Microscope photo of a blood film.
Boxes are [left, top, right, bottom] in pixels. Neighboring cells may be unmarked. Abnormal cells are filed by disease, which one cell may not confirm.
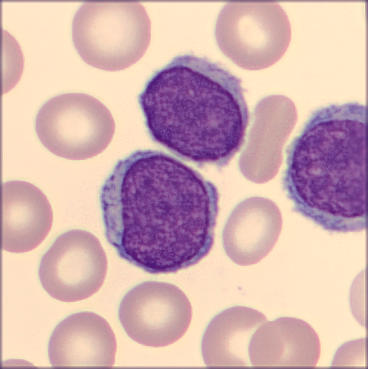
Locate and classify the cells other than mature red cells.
3 cells are marked: marginal zone lymphoma cell (3).
Marginal zone lymphoma cell: [98, 148, 219, 275]
Marginal zone lymphoma cell: [124, 56, 262, 160]
Marginal zone lymphoma cell: [292, 87, 368, 234]